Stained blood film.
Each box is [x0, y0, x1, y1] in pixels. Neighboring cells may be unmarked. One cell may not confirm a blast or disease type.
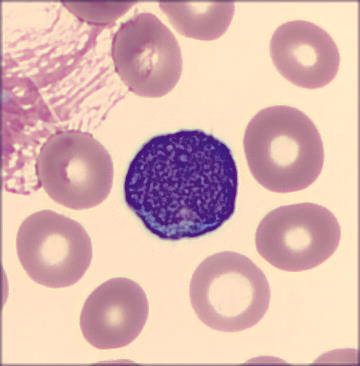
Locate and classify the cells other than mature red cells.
Lymphoblast: [122, 126, 239, 241]